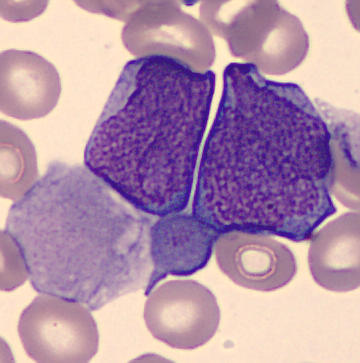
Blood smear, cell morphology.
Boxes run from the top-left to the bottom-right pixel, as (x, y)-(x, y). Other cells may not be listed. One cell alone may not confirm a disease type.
Myeloblast: (83, 45)-(199, 222)
Myeloblast: (192, 62)-(342, 243)